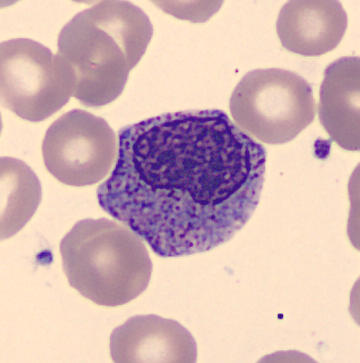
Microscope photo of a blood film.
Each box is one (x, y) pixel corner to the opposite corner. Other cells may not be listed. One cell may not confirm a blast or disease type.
(97, 105) to (269, 256): promyelocyte